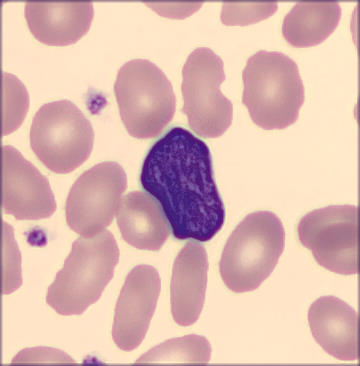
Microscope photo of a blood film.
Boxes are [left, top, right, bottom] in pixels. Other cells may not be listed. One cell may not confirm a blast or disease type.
[138, 124, 225, 241]: lymphoblast